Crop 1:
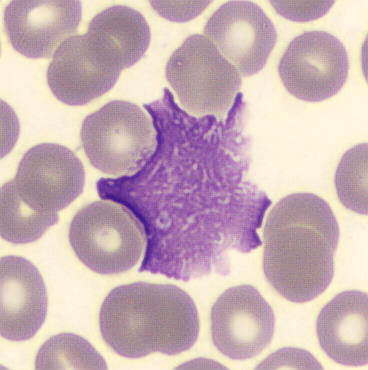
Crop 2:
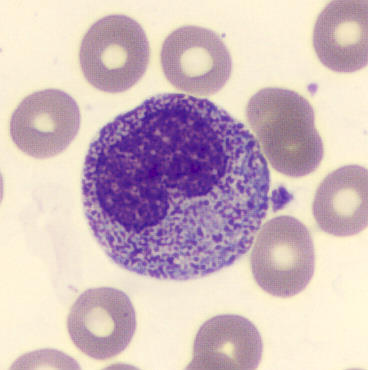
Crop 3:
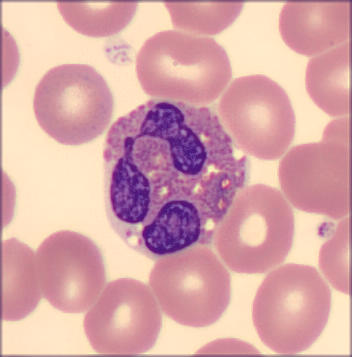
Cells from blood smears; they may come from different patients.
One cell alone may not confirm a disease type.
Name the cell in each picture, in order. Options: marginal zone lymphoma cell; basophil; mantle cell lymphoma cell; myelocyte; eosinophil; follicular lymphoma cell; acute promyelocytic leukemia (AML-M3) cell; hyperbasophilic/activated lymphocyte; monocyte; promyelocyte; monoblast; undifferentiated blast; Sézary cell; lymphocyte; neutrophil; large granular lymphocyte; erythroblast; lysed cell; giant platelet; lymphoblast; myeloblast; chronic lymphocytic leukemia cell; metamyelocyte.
Crop 1: lysed cell
Crop 2: metamyelocyte
Crop 3: eosinophil